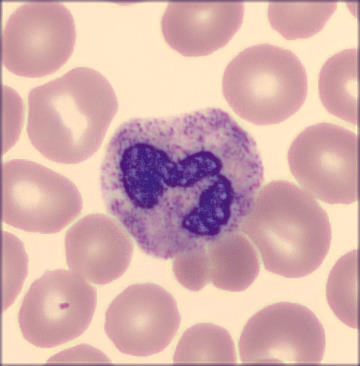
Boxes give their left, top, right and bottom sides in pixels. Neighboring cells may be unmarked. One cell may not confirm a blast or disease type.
Peripheral blood smear.
Neutrophil: left=98, top=109, right=264, bottom=261